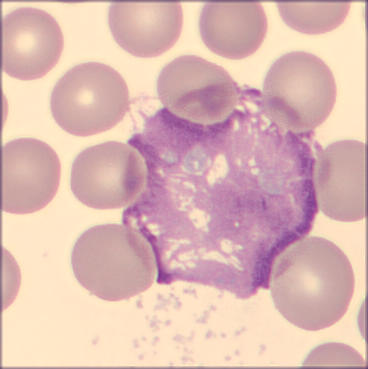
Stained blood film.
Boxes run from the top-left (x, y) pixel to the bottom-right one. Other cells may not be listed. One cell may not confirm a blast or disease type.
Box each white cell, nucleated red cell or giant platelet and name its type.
Lysed cell: (121, 79) to (317, 300)